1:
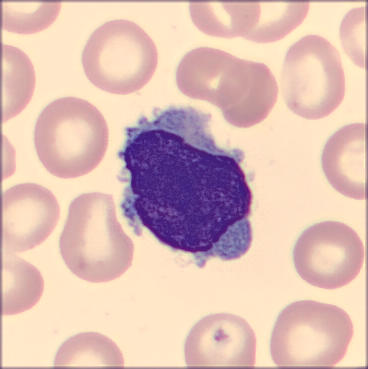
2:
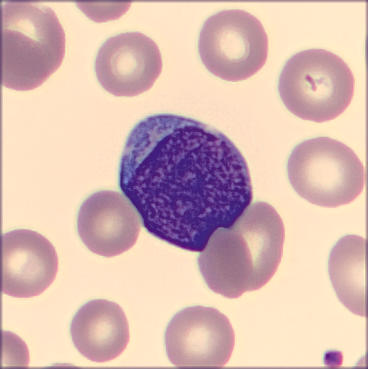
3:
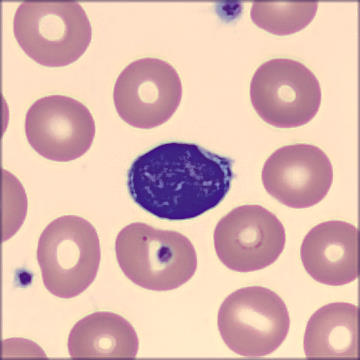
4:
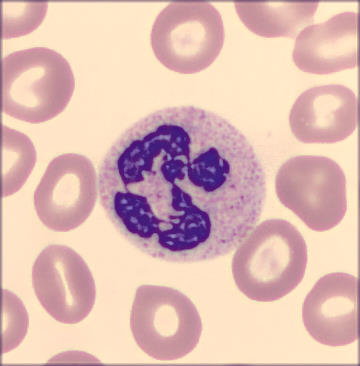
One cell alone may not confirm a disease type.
Stained blood films; one typed cell per picture, not always from one patient.
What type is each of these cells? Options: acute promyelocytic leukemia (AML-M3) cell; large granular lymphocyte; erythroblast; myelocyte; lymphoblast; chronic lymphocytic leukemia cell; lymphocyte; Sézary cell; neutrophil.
1: Sézary cell
2: lymphoblast
3: chronic lymphocytic leukemia cell
4: neutrophil